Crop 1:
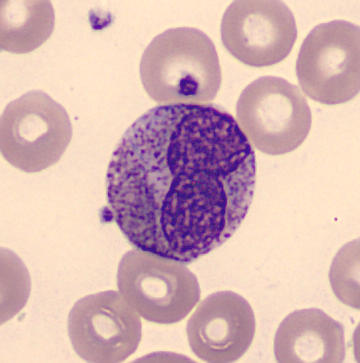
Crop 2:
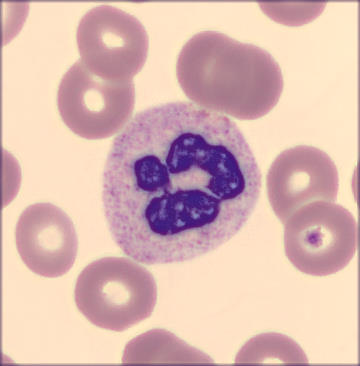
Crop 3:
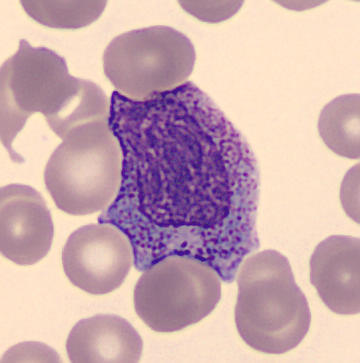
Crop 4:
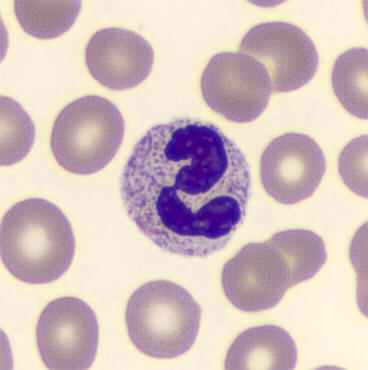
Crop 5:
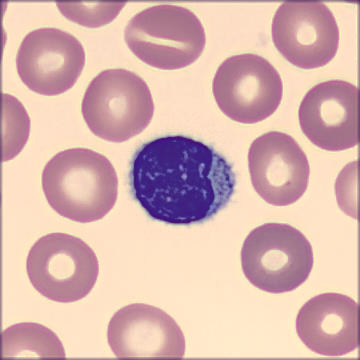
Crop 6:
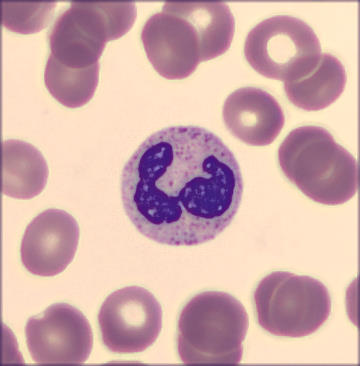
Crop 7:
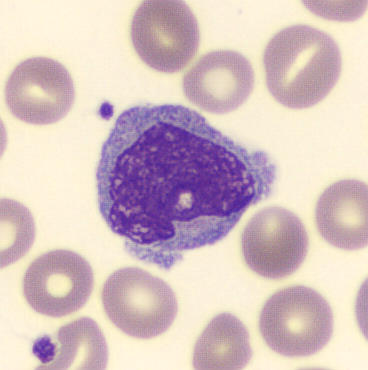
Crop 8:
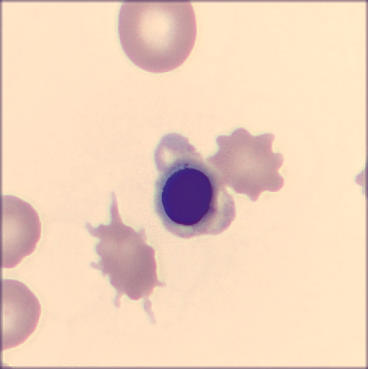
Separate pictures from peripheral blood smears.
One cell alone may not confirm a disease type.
Crop 1: metamyelocyte
Crop 2: neutrophil
Crop 3: promyelocyte
Crop 4: neutrophil
Crop 5: chronic lymphocytic leukemia cell
Crop 6: neutrophil
Crop 7: monocyte
Crop 8: erythroblast